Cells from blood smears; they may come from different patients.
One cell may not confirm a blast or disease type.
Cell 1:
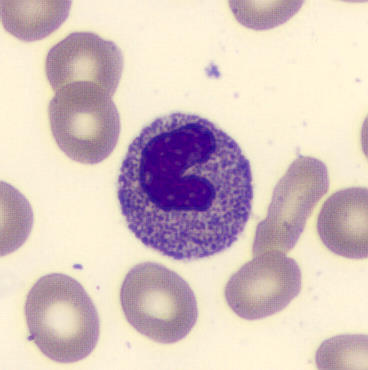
Neutrophil.
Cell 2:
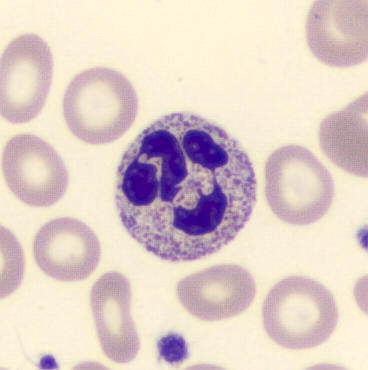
Neutrophil.
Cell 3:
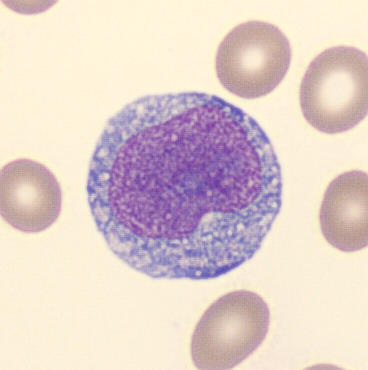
Monoblast.